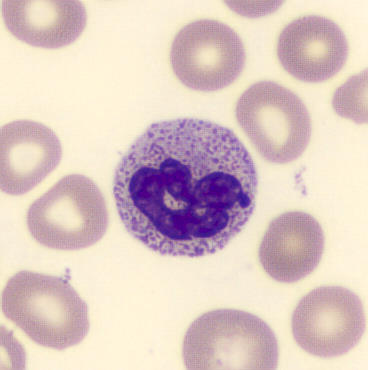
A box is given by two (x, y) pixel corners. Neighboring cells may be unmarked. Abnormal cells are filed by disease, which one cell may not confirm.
Blood smear, cell morphology.
(110, 115)-(260, 262): neutrophil